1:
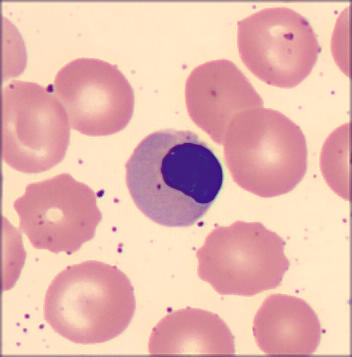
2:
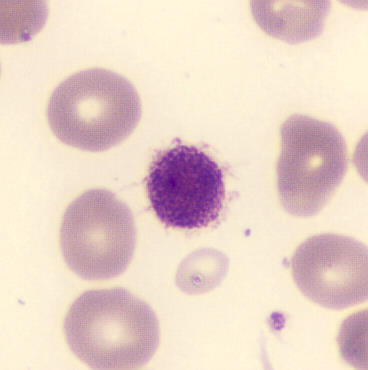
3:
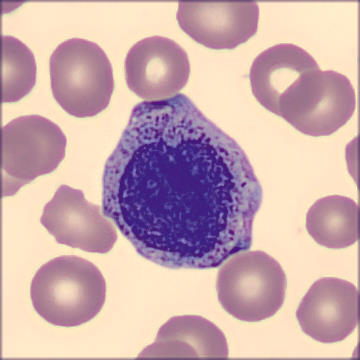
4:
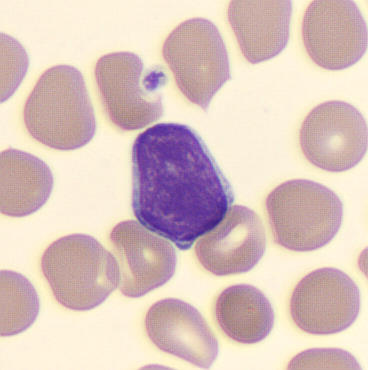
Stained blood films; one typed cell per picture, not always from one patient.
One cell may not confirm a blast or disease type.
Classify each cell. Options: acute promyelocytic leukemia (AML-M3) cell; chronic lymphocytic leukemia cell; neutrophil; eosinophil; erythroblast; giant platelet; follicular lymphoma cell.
1: erythroblast
2: giant platelet
3: acute promyelocytic leukemia (AML-M3) cell
4: chronic lymphocytic leukemia cell